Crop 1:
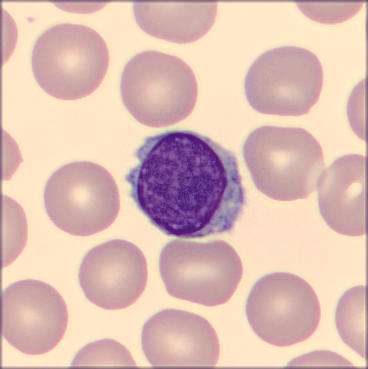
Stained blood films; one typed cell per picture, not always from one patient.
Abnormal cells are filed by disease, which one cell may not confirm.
Chronic lymphocytic leukemia cell.
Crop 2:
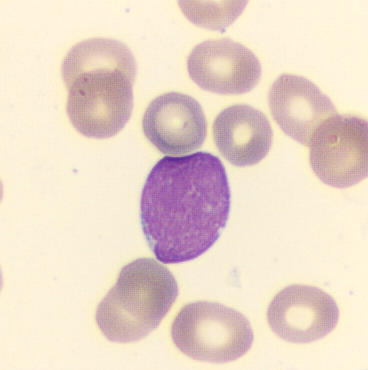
Lymphoblast.
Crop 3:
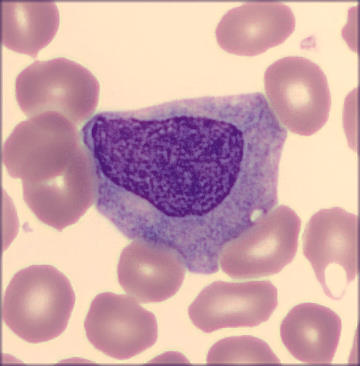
Monocyte.